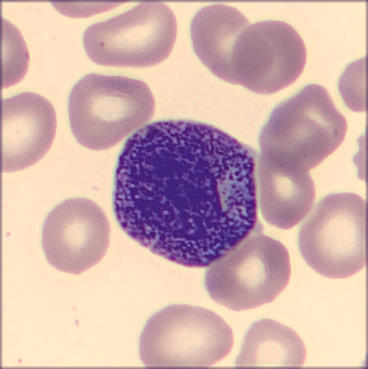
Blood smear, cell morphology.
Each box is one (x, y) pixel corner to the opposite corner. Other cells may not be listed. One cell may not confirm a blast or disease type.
Promyelocyte: (109, 117) to (259, 268)